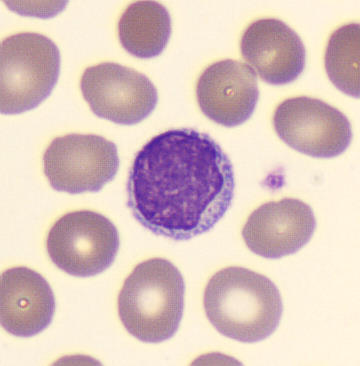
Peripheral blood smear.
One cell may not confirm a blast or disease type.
Lymphocyte.